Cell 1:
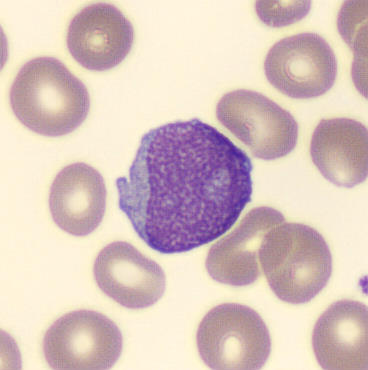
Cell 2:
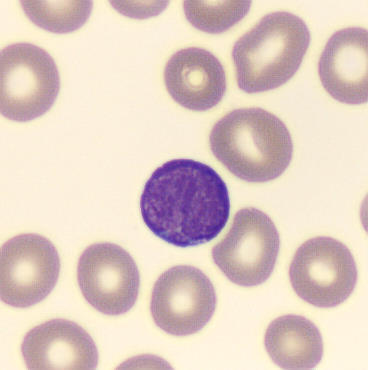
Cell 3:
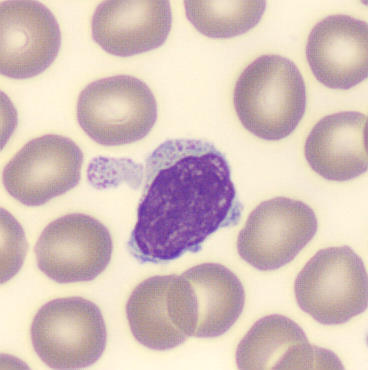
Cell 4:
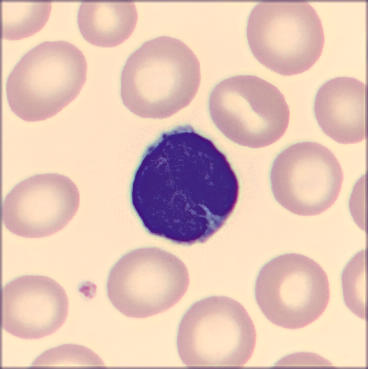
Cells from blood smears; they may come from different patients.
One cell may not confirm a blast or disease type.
Cell 1: undifferentiated blast
Cell 2: follicular lymphoma cell
Cell 3: large granular lymphocyte
Cell 4: Sézary cell